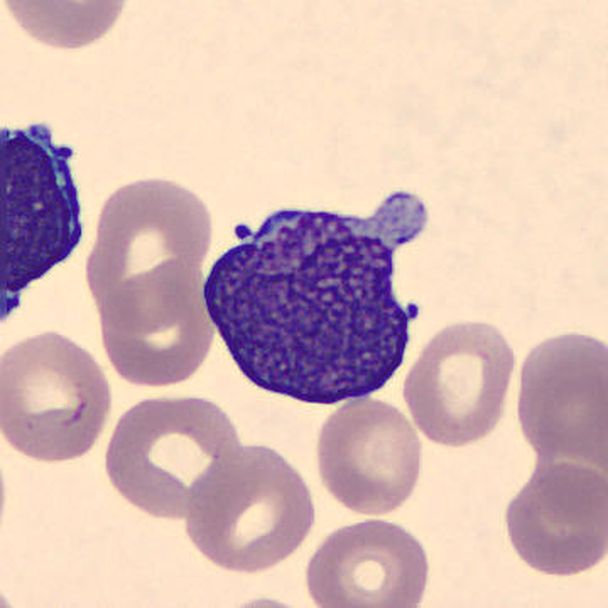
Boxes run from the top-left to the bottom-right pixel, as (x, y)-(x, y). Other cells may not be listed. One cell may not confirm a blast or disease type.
Stained blood film.
Undifferentiated blast: (190, 181)-(402, 387)